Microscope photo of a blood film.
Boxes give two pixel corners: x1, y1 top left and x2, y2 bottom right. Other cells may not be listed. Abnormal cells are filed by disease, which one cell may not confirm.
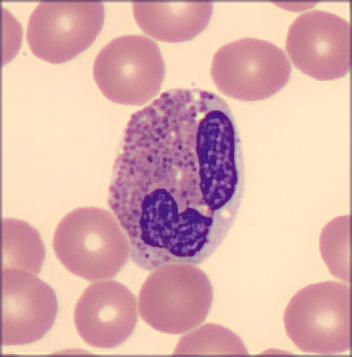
x1=107 y1=84 x2=246 y2=273: eosinophil